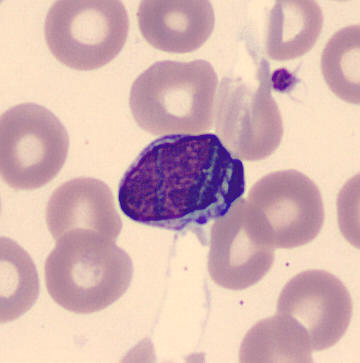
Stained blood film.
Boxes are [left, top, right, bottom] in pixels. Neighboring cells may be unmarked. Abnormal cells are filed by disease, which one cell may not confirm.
Chronic lymphocytic leukemia cell: [116, 131, 244, 233]